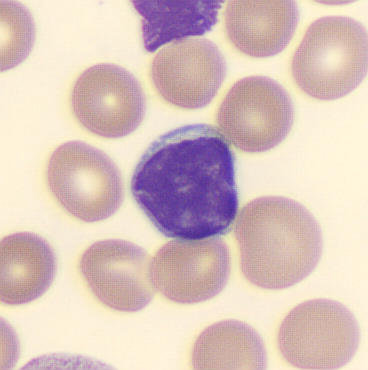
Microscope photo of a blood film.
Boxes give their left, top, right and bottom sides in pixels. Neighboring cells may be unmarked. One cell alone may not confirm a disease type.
Chronic lymphocytic leukemia cell: left=2, top=350, right=141, bottom=370
Chronic lymphocytic leukemia cell: left=126, top=1, right=230, bottom=55
Chronic lymphocytic leukemia cell: left=130, top=119, right=241, bottom=241
3 cells are marked: chronic lymphocytic leukemia cell (3).